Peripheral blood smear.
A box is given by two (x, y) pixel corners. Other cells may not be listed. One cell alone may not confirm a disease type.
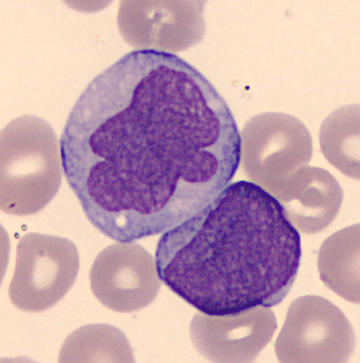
(43, 39)-(211, 204): monocyte
(153, 180)-(298, 315): undifferentiated blast